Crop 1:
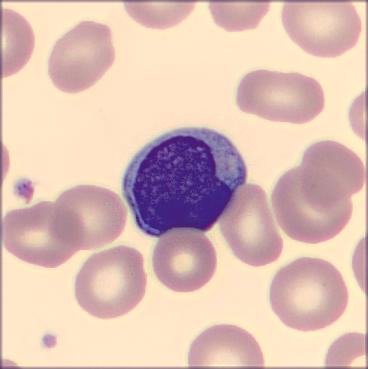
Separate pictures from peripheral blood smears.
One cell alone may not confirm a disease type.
Chronic lymphocytic leukemia cell.
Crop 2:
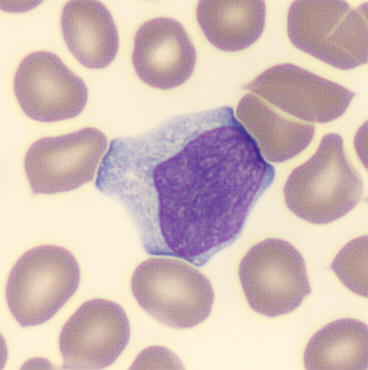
Hyperbasophilic/activated lymphocyte.